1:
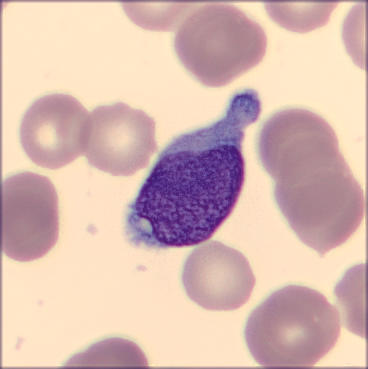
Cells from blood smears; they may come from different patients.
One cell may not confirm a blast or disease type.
Monocyte.
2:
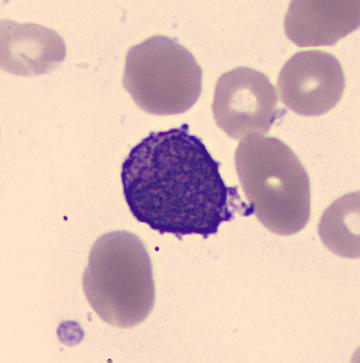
Acute promyelocytic leukemia (AML-M3) cell.
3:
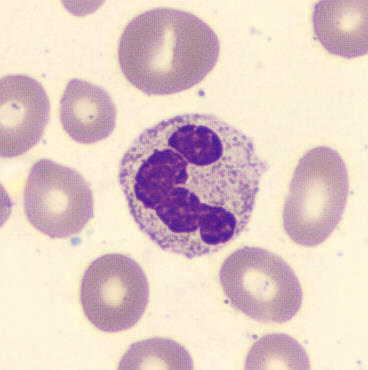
Neutrophil.
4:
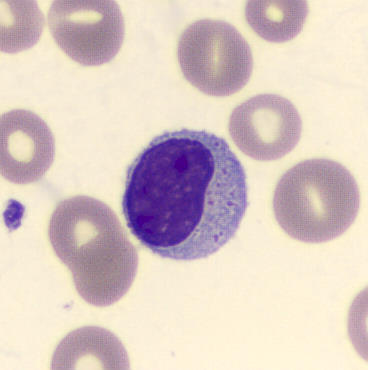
Large granular lymphocyte.